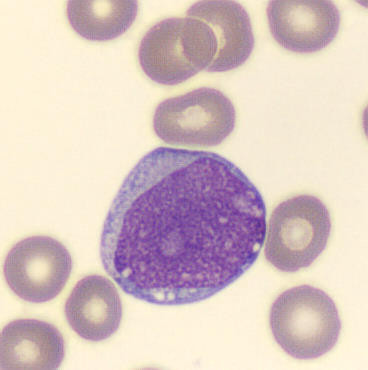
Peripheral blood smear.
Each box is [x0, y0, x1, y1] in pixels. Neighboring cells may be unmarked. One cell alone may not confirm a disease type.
Undifferentiated blast: [96, 143, 268, 306]